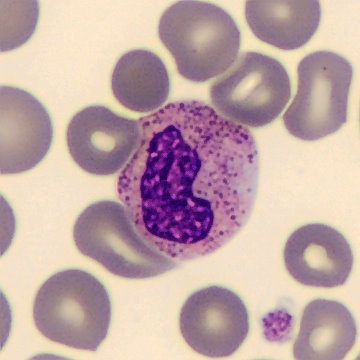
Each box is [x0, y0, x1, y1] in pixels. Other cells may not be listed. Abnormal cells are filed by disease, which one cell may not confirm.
Peripheral blood smear.
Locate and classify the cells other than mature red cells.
Neutrophil: [114, 98, 262, 262]